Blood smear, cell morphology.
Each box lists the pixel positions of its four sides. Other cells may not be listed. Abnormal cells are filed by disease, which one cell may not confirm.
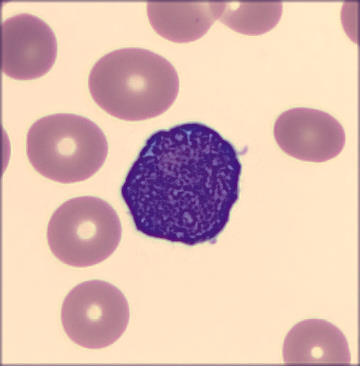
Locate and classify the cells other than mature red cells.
Lymphoblast: left=119, top=120, right=243, bottom=247